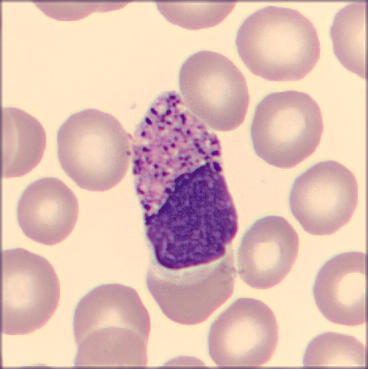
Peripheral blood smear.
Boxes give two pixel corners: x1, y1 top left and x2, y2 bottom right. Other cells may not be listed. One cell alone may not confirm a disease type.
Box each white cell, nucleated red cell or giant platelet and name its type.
Basophil: x1=131 y1=83 x2=239 y2=318